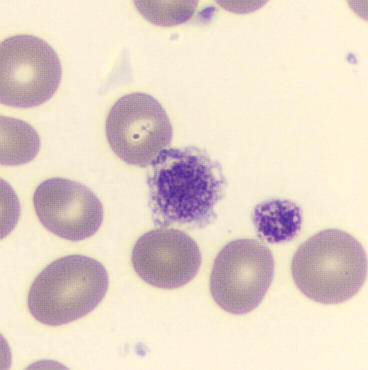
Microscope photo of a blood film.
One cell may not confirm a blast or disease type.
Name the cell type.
This is a giant platelet.